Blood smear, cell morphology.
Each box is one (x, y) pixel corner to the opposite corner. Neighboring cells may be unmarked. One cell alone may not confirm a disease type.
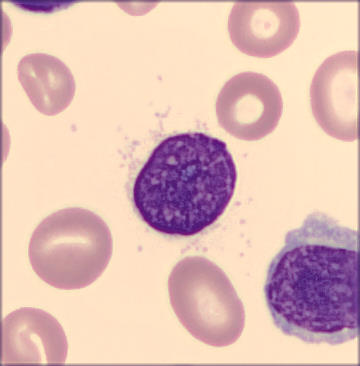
Chronic lymphocytic leukemia cell: (0, 0) to (104, 14)
Chronic lymphocytic leukemia cell: (129, 130) to (237, 238)